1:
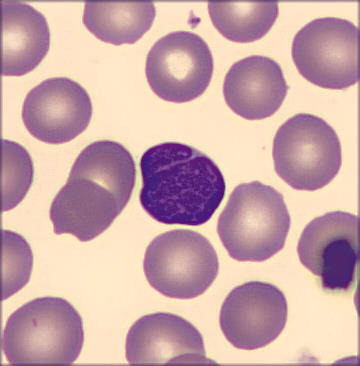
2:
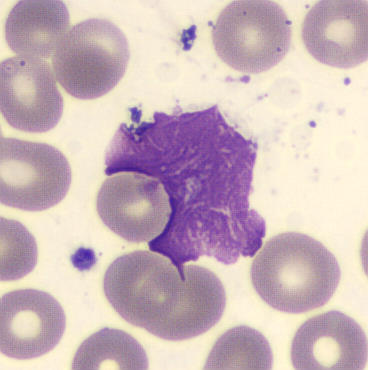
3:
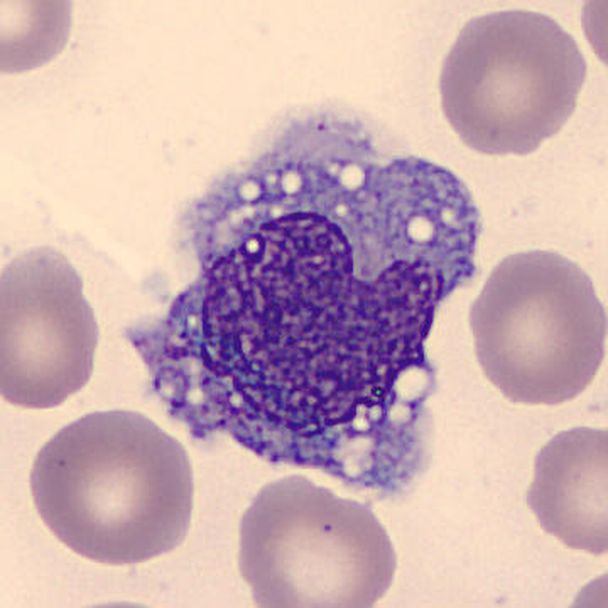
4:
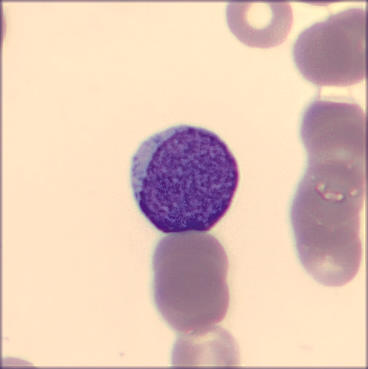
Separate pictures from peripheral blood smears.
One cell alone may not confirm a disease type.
1: follicular lymphoma cell
2: lysed cell
3: monocyte
4: undifferentiated blast